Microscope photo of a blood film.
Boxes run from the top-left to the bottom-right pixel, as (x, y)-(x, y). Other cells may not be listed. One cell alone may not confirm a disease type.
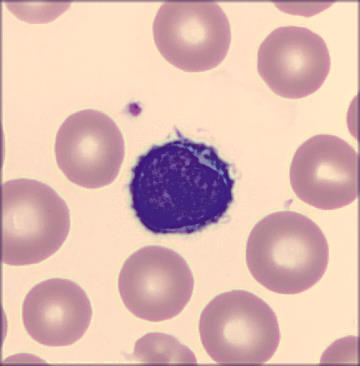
Lymphocyte: (126, 134)-(237, 237)